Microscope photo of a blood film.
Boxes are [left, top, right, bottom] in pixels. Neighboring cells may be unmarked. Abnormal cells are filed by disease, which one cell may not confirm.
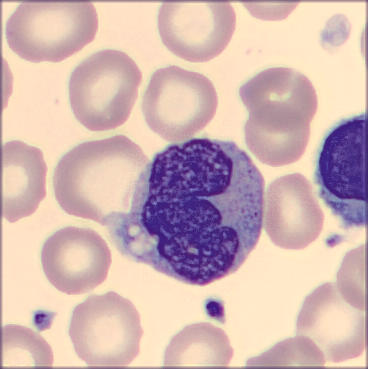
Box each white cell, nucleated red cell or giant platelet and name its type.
Monocyte: [116, 135, 265, 287]
Lymphocyte: [294, 92, 368, 230]